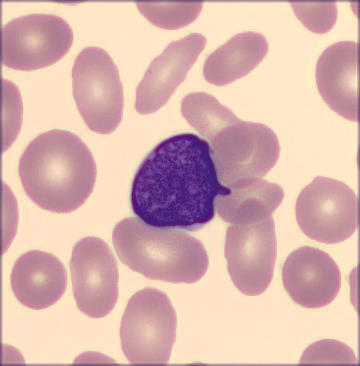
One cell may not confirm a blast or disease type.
Peripheral blood smear.
Cell type: lymphoblast.